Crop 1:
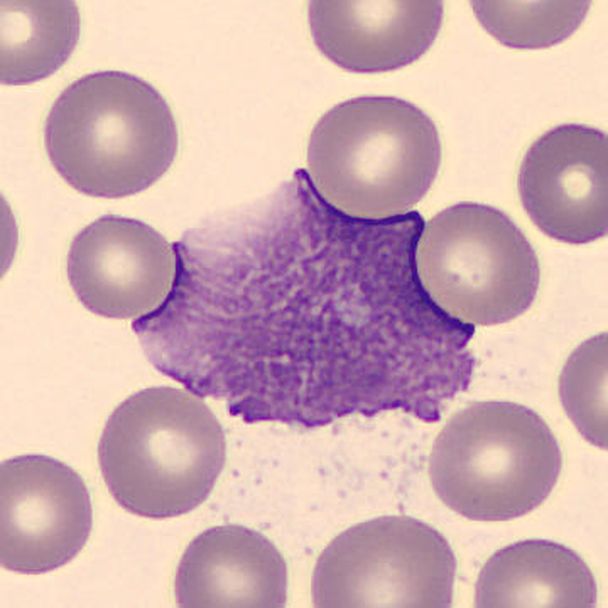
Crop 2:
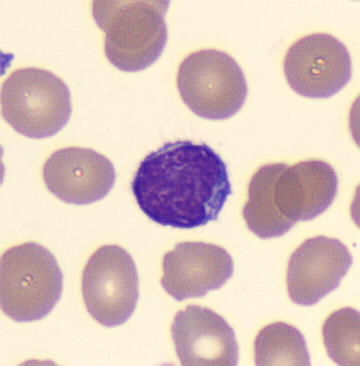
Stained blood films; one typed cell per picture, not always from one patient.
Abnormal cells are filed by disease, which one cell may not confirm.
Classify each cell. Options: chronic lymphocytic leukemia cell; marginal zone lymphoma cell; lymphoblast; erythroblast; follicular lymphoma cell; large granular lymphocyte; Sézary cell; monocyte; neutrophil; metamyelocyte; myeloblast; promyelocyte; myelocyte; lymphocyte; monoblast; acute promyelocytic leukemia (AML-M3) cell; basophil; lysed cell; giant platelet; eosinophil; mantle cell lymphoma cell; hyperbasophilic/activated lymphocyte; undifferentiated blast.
Crop 1: lysed cell
Crop 2: lymphocyte